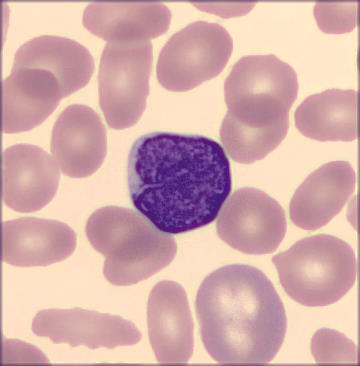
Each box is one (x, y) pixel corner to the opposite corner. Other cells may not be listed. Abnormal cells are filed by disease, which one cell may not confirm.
Blood smear, cell morphology.
Lymphoblast: (126, 129) to (232, 234)